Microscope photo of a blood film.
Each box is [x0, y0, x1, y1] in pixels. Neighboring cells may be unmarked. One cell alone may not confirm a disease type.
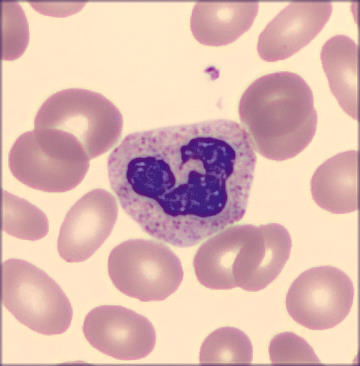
Neutrophil: [107, 116, 256, 247]